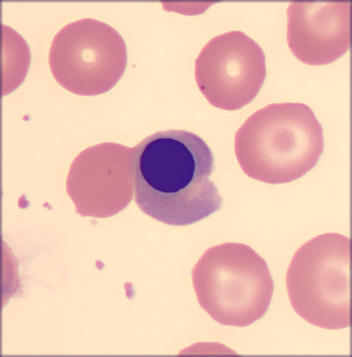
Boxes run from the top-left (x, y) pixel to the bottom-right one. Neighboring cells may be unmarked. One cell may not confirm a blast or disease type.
Peripheral blood smear.
Erythroblast: (132, 128) to (219, 226)